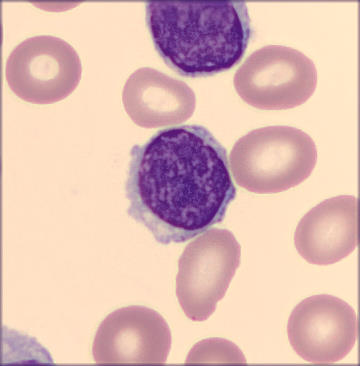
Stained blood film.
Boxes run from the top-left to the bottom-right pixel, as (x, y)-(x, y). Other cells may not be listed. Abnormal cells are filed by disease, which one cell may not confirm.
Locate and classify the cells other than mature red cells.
Chronic lymphocytic leukemia cell: (124, 123)-(236, 245)
Chronic lymphocytic leukemia cell: (143, 0)-(254, 102)